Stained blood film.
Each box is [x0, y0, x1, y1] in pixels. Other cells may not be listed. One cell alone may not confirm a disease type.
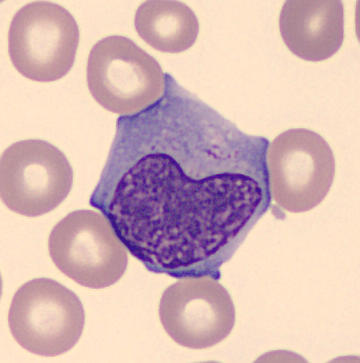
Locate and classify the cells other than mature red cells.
Hyperbasophilic/activated lymphocyte: [89, 76, 268, 283]